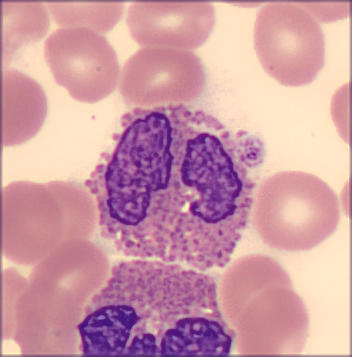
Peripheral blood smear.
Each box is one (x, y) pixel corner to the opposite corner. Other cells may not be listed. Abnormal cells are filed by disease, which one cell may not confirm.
(74, 258) to (236, 357): eosinophil
(87, 98) to (256, 271): eosinophil